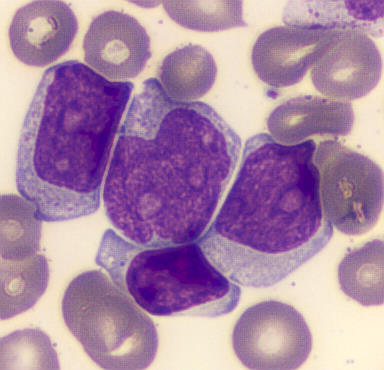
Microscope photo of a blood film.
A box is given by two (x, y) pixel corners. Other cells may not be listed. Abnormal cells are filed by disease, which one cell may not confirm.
4 cells are marked: monoblast (3) and lymphocyte (1).
Monoblast: (0, 49)-(120, 214)
Monoblast: (85, 62)-(227, 229)
Lymphocyte: (105, 232)-(236, 318)
Monoblast: (212, 119)-(341, 275)